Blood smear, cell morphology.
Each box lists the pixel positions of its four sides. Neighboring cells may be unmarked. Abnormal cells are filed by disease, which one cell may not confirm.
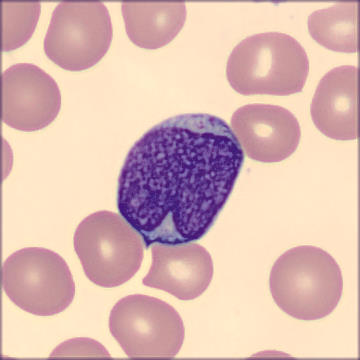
Undifferentiated blast: left=114, top=112, right=246, bottom=250